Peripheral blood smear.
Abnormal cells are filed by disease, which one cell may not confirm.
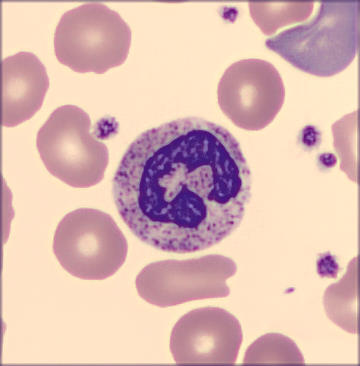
This is a neutrophil.